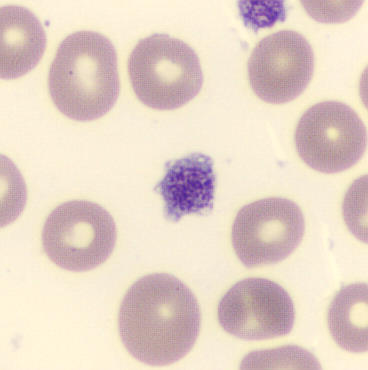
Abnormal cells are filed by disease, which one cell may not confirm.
Microscope photo of a blood film.
The cell is a giant platelet.